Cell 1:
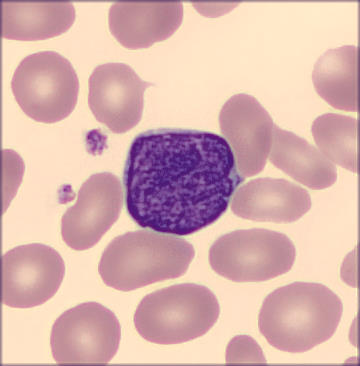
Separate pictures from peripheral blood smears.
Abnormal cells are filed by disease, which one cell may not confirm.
Lymphoblast.
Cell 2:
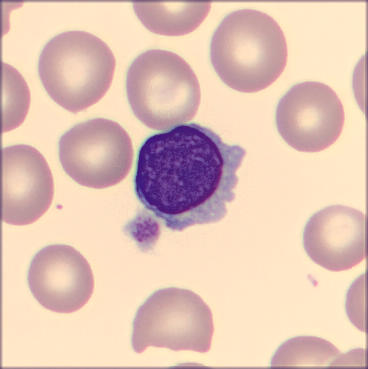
Chronic lymphocytic leukemia cell.
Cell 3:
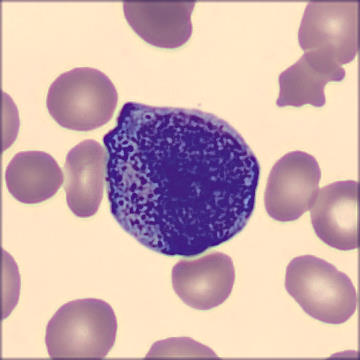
Acute promyelocytic leukemia (AML-M3) cell.
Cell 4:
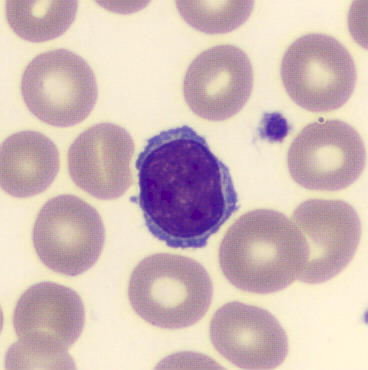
Lymphocyte.
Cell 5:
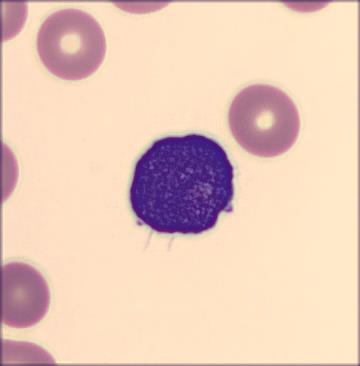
Lymphoblast.
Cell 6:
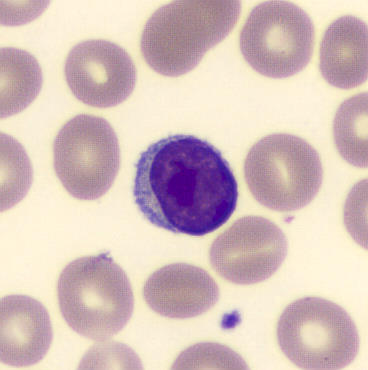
Lymphocyte.